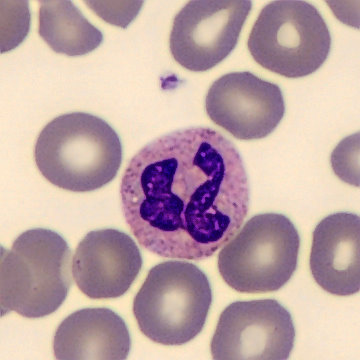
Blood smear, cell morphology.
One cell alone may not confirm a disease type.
This is a neutrophil.